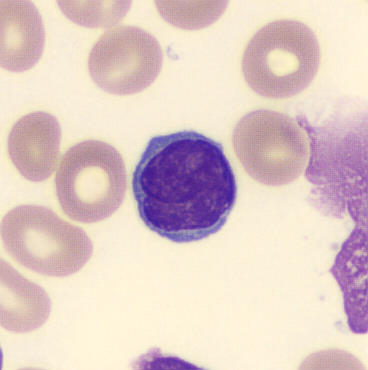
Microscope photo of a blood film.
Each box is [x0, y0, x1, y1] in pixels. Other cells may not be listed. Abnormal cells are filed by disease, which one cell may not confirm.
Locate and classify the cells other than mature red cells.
Mantle cell lymphoma cell: [130, 126, 239, 245]